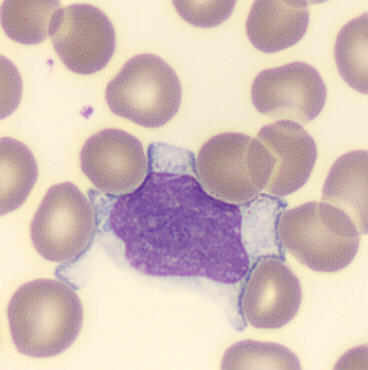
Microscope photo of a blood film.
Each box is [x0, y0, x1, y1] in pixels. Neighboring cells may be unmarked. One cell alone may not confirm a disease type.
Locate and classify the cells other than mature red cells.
Hyperbasophilic/activated lymphocyte: [88, 138, 316, 319]